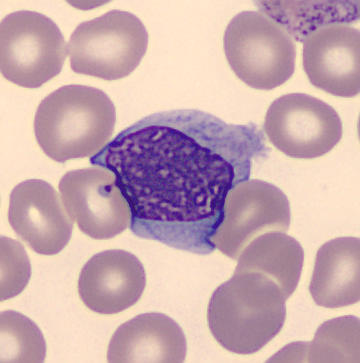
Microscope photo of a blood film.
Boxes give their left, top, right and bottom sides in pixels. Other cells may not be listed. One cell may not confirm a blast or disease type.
Hyperbasophilic/activated lymphocyte: left=91, top=104, right=263, bottom=255